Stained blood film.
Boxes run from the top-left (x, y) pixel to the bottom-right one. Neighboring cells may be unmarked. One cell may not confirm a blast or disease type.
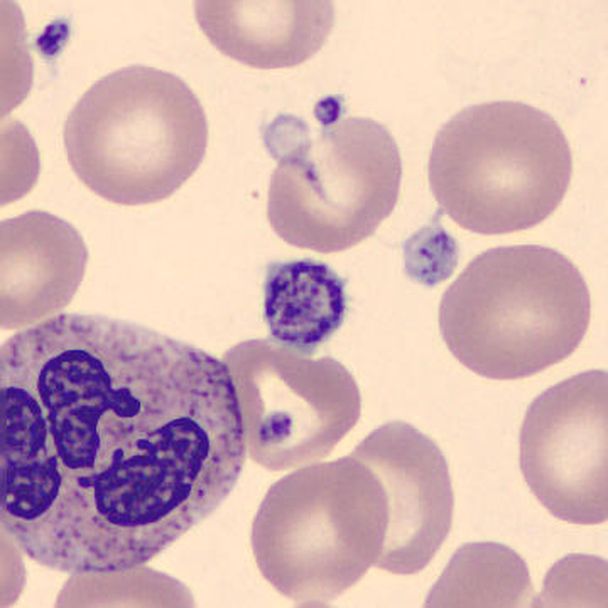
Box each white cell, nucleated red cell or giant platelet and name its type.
Neutrophil: (0, 310) to (247, 576)